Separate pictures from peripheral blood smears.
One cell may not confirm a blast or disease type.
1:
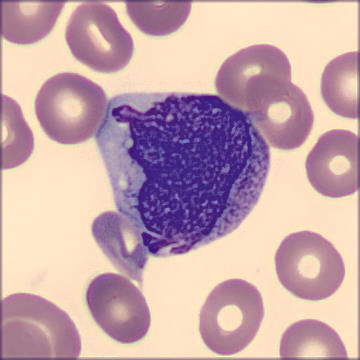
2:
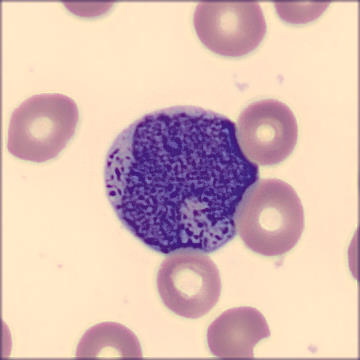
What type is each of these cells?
1: acute promyelocytic leukemia (AML-M3) cell
2: acute promyelocytic leukemia (AML-M3) cell